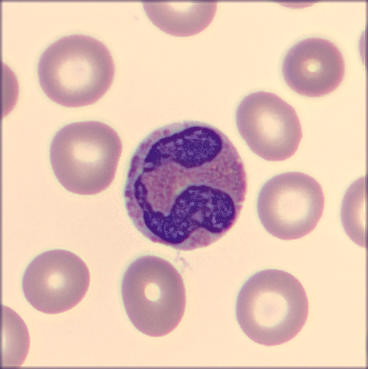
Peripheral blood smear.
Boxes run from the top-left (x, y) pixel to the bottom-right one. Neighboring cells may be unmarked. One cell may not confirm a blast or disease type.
(122, 119) to (247, 252): eosinophil